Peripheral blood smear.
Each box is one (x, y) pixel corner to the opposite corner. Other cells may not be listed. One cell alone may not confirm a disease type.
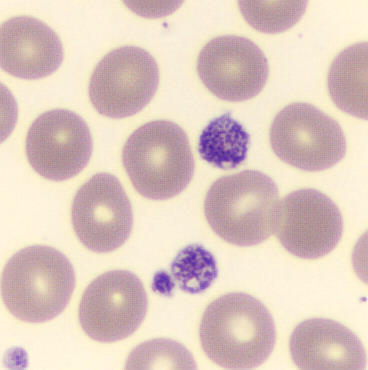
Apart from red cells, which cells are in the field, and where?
Giant platelet: (188, 106) to (275, 183)